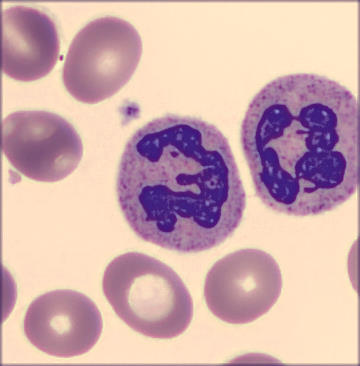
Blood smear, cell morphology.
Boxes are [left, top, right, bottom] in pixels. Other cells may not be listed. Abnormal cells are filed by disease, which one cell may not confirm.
Neutrophil: [113, 114, 247, 255]
Neutrophil: [238, 70, 358, 218]